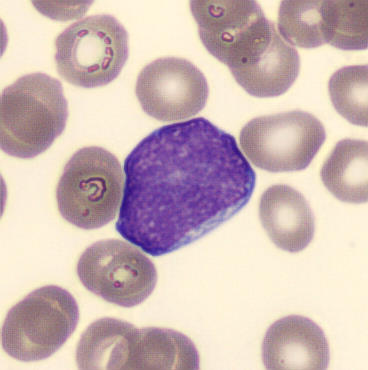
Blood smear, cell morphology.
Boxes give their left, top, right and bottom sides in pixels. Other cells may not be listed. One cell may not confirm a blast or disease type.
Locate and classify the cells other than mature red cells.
Lymphoblast: left=112, top=113, right=259, bottom=260